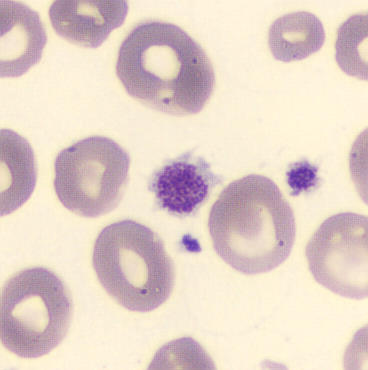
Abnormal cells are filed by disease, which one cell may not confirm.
Peripheral blood smear.
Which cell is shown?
Giant platelet.